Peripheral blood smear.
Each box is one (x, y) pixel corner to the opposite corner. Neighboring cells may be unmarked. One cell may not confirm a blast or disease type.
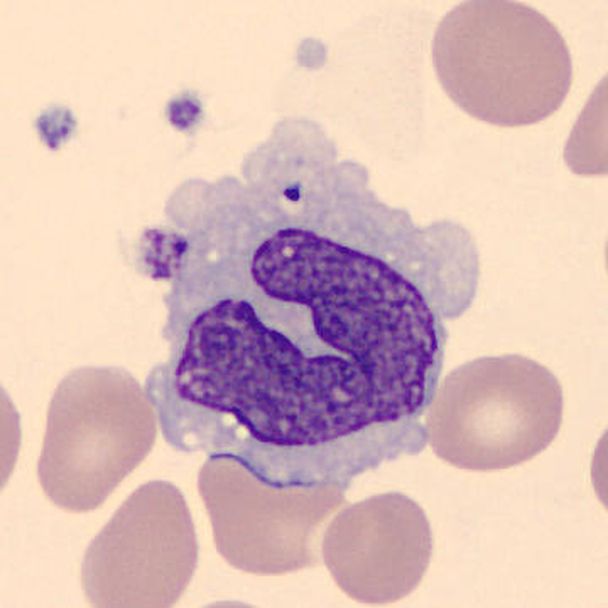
Monocyte: (148, 153) to (449, 493)